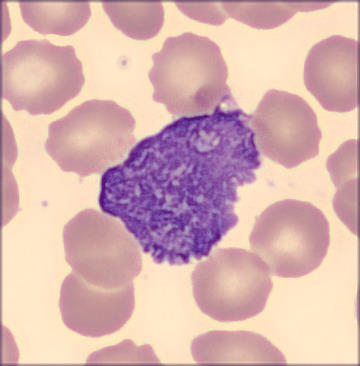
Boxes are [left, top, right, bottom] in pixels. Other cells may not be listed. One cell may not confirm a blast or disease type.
Microscope photo of a blood film.
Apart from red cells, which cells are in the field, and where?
Lysed cell: [97, 91, 260, 269]